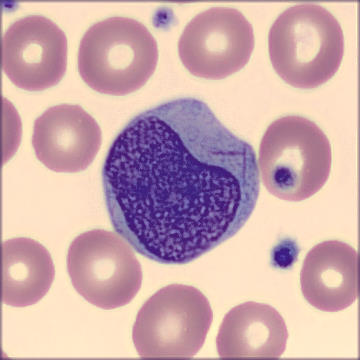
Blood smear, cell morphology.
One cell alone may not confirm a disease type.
This is a myeloblast.